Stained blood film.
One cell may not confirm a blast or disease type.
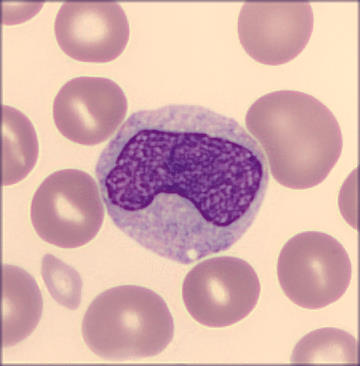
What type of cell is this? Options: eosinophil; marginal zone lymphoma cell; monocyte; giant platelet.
This is a monocyte.